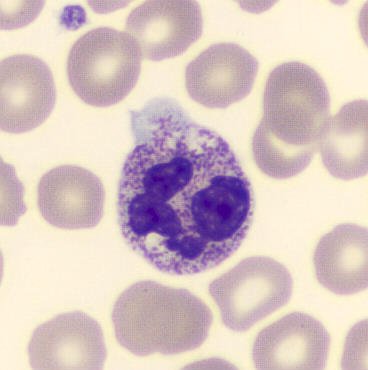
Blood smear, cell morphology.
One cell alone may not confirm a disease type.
Neutrophil.